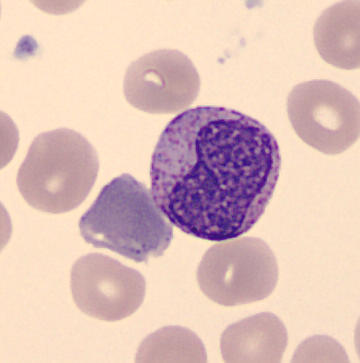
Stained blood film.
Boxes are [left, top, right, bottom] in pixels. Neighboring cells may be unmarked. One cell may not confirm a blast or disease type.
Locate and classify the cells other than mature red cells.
Metamyelocyte: [146, 102, 281, 242]